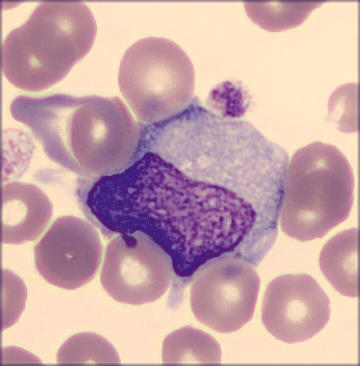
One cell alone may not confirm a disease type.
Stained blood film.
Cell type: monocyte.